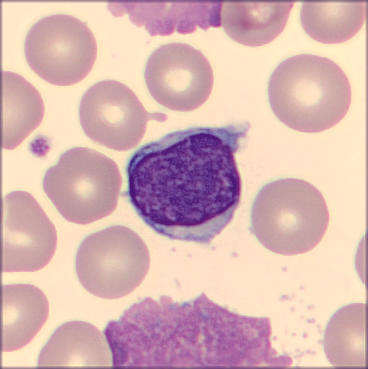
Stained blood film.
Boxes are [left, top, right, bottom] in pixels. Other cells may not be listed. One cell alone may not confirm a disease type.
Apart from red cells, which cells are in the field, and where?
Lysed cell: [83, 273, 301, 360]
Chronic lymphocytic leukemia cell: [125, 124, 245, 244]